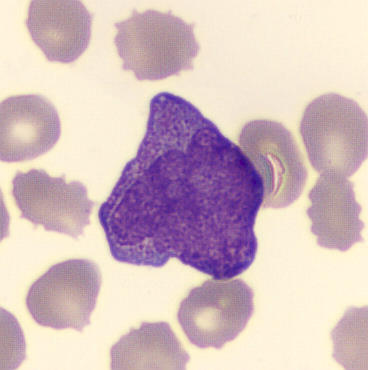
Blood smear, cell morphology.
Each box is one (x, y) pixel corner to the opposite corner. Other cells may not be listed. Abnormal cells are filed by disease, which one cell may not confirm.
Acute promyelocytic leukemia (AML-M3) cell: (96, 91) to (265, 281)